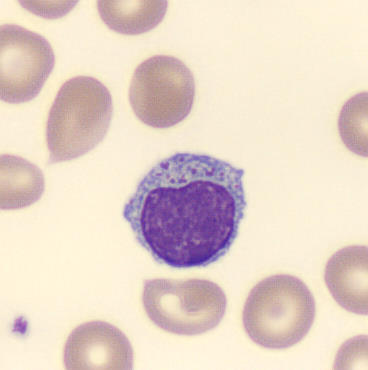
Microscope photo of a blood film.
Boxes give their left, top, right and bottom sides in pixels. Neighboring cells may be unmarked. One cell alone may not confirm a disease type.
Large granular lymphocyte: left=122, top=148, right=250, bottom=272